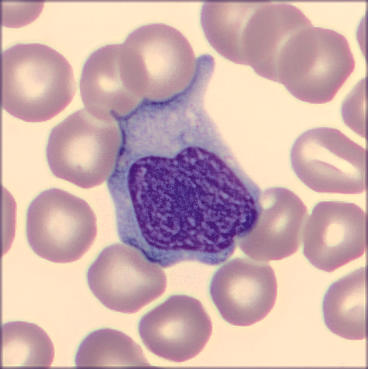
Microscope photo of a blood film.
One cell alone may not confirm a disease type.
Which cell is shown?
Hyperbasophilic/activated lymphocyte.